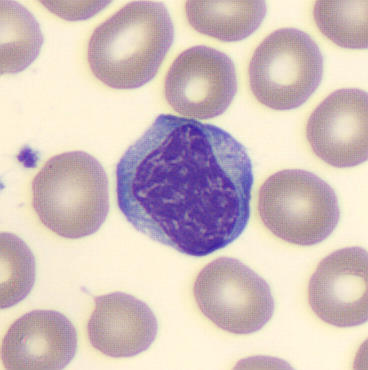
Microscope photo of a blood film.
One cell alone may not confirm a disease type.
Hyperbasophilic/activated lymphocyte.